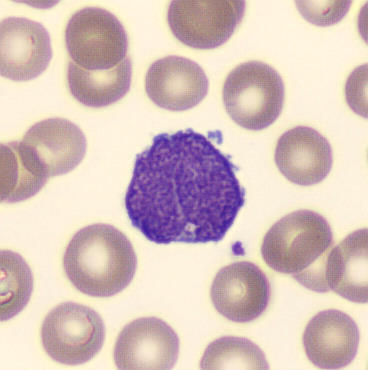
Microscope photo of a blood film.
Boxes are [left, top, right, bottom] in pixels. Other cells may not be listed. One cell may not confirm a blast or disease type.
Acute promyelocytic leukemia (AML-M3) cell: [121, 125, 247, 250]